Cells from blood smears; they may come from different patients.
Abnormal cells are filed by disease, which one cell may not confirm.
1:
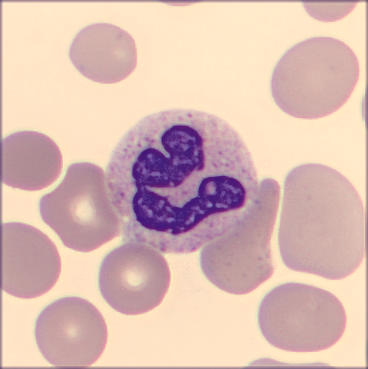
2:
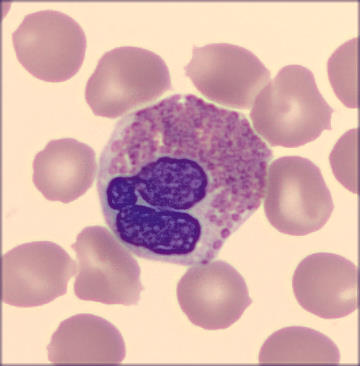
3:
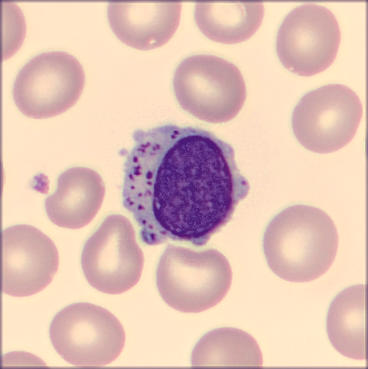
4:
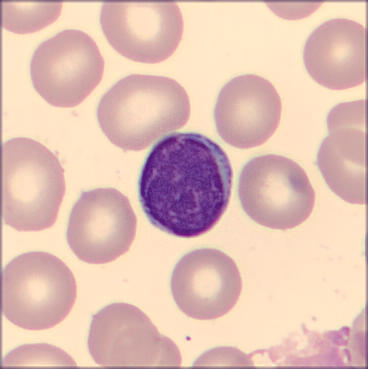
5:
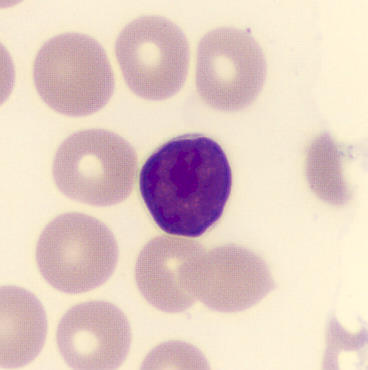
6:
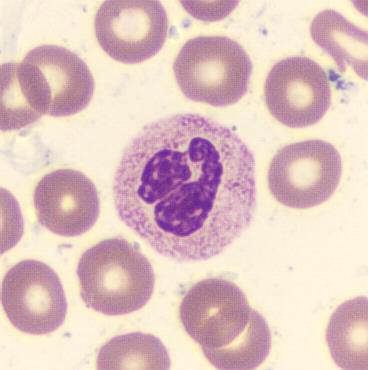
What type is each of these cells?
1: neutrophil
2: eosinophil
3: large granular lymphocyte
4: lymphocyte
5: follicular lymphoma cell
6: neutrophil